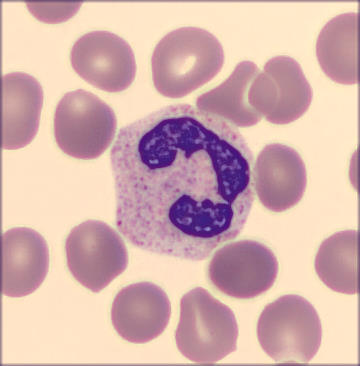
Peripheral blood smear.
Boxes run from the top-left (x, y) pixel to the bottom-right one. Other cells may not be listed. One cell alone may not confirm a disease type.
Neutrophil: (110, 102) to (254, 260)